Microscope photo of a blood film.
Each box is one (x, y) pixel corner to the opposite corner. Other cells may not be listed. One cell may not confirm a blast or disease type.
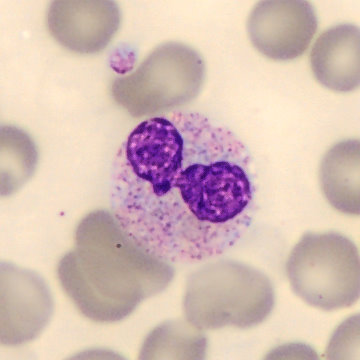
Neutrophil: (107, 108) to (259, 265)